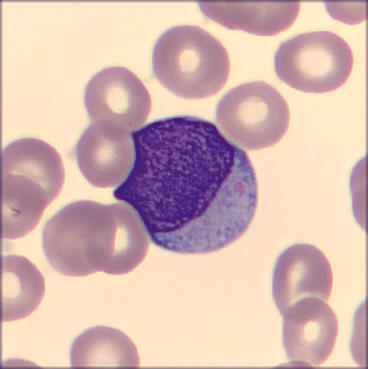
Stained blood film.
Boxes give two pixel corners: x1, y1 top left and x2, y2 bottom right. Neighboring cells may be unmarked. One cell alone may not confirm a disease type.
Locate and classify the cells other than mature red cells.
Myeloblast: x1=114 y1=113 x2=259 y2=257